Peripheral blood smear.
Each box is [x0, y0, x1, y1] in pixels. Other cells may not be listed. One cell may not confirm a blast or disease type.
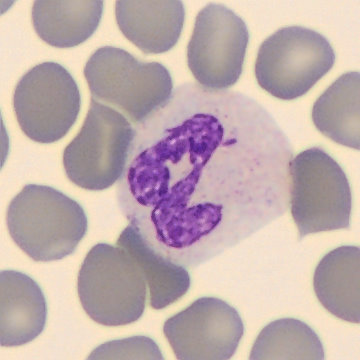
[118, 82, 299, 268]: neutrophil